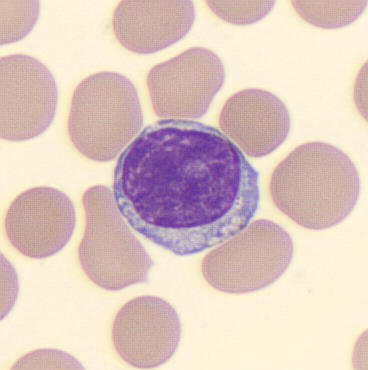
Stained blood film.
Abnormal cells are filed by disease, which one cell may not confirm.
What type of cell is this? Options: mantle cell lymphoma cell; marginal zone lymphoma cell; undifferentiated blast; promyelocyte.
The cell is a mantle cell lymphoma cell.